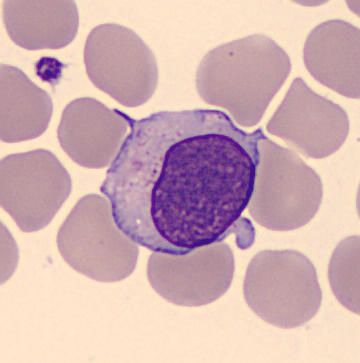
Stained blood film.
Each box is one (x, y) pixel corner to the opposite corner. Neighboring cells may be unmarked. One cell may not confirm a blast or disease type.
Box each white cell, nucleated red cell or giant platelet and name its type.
Large granular lymphocyte: (101, 107) to (257, 257)